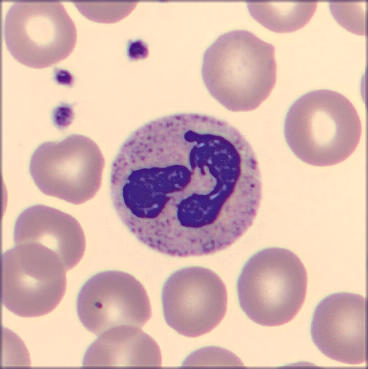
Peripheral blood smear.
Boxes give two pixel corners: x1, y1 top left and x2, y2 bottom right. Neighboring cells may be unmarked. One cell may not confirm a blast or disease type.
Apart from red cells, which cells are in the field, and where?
Neutrophil: x1=108 y1=109 x2=262 y2=258